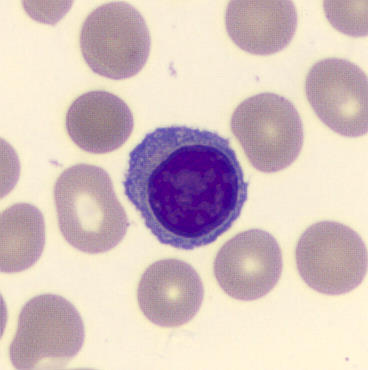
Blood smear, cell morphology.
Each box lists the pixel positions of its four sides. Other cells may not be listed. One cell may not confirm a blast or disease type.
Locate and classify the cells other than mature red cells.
Lymphocyte: left=122, top=122, right=250, bottom=251